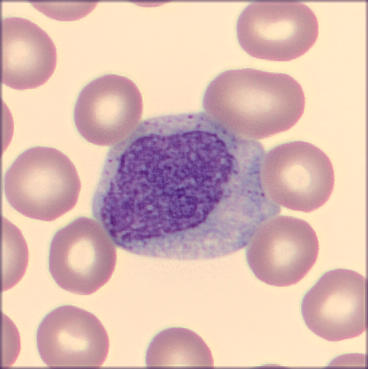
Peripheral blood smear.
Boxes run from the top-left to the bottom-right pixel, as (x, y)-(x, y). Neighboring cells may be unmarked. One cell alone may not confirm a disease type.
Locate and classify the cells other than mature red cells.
Monocyte: (90, 109)-(270, 262)